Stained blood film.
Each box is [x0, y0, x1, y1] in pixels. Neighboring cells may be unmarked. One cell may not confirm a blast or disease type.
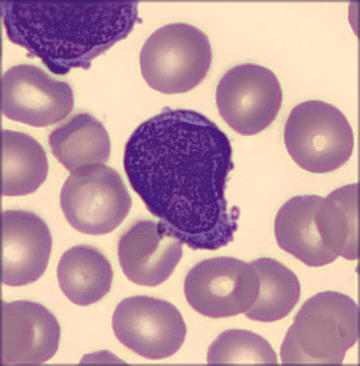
Acute promyelocytic leukemia (AML-M3) cell: [0, 0, 126, 64]
Acute promyelocytic leukemia (AML-M3) cell: [122, 105, 237, 251]